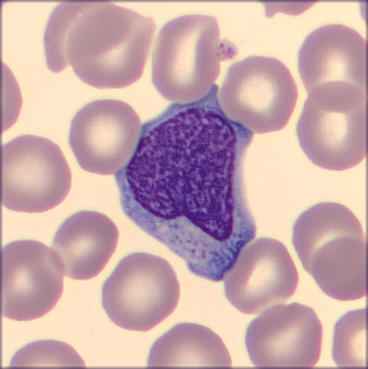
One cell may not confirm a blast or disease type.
Blood smear, cell morphology.
Hyperbasophilic/activated lymphocyte.